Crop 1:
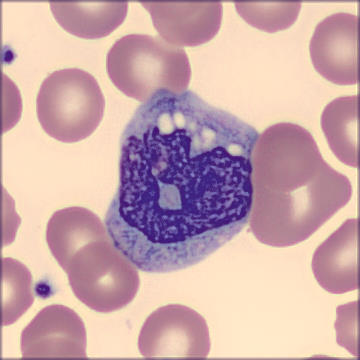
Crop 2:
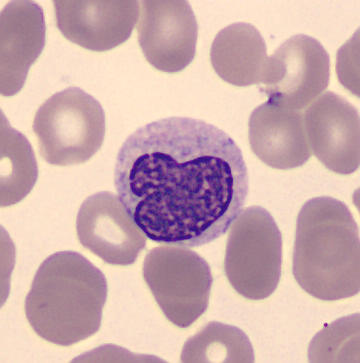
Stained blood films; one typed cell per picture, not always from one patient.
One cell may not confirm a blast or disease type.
Crop 1: monocyte
Crop 2: metamyelocyte